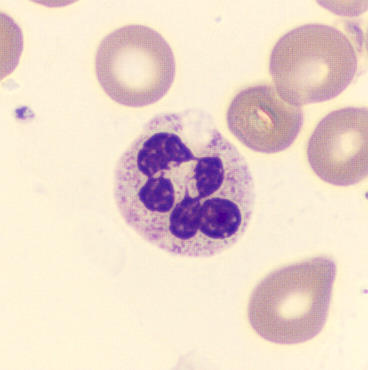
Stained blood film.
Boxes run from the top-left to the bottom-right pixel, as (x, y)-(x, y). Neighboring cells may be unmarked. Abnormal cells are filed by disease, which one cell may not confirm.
(112, 106)-(256, 259): neutrophil